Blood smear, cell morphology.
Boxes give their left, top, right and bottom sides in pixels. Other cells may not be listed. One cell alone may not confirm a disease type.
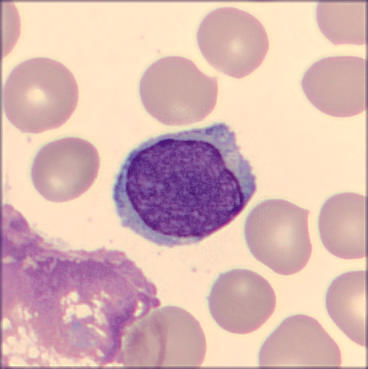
Chronic lymphocytic leukemia cell: left=0, top=203, right=117, bottom=369
Chronic lymphocytic leukemia cell: left=108, top=122, right=256, bottom=250